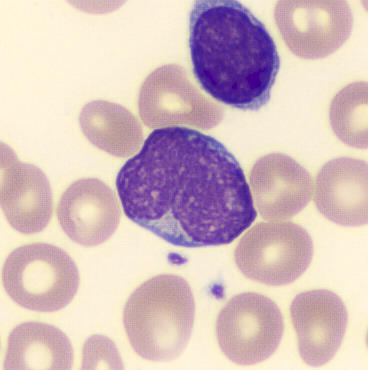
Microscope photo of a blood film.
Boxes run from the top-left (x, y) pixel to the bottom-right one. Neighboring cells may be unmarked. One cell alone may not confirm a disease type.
Mantle cell lymphoma cell: (113, 124) to (257, 250)
Lymphocyte: (186, 0) to (281, 111)